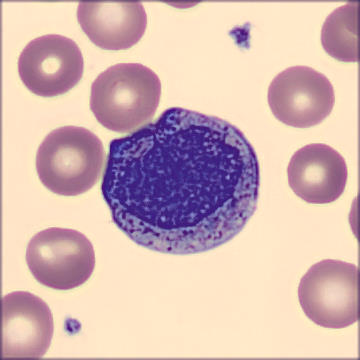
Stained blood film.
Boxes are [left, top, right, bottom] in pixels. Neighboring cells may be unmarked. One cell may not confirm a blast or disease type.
[99, 106, 262, 256]: acute promyelocytic leukemia (AML-M3) cell